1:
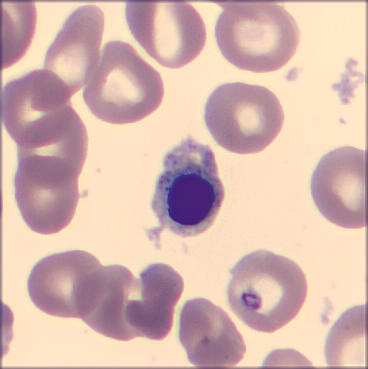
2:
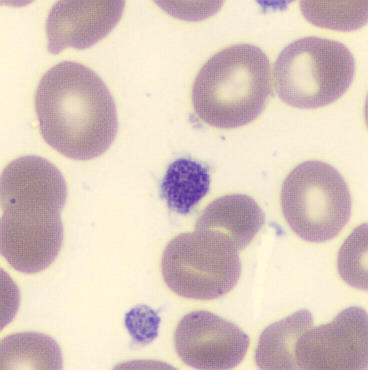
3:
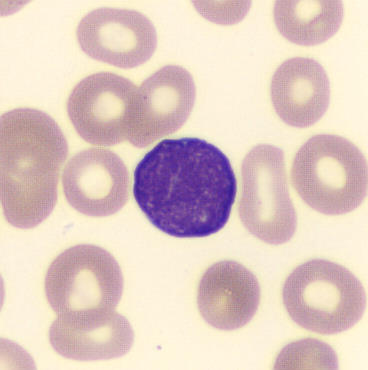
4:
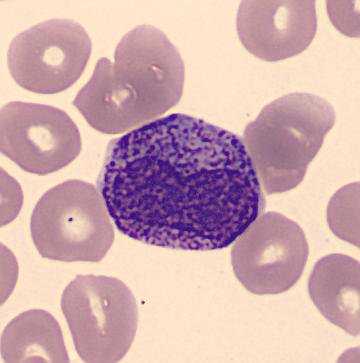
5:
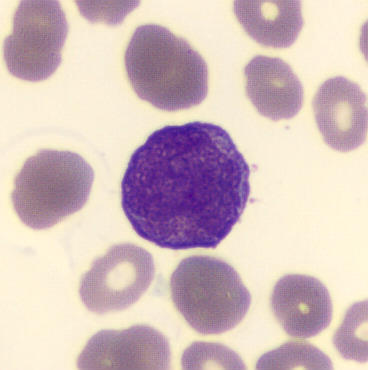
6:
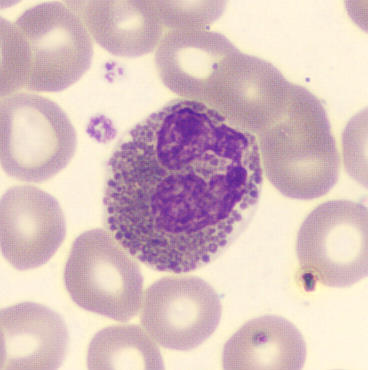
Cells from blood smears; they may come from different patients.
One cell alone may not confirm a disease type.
1: erythroblast
2: giant platelet
3: mantle cell lymphoma cell
4: promyelocyte
5: acute promyelocytic leukemia (AML-M3) cell
6: eosinophil